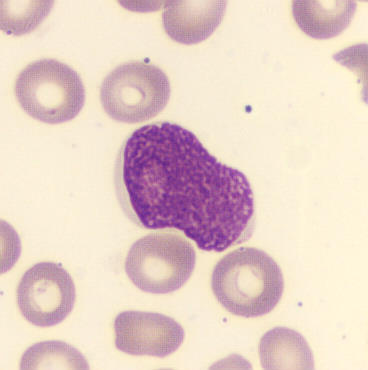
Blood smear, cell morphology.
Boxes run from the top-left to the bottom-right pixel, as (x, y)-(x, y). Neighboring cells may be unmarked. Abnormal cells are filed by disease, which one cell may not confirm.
Lymphoblast: (112, 119)-(257, 254)